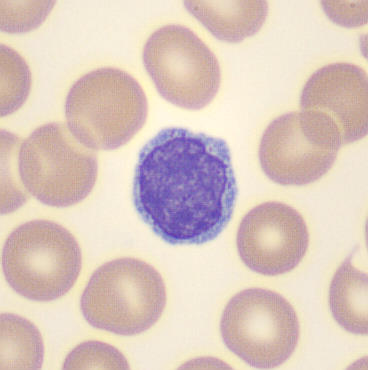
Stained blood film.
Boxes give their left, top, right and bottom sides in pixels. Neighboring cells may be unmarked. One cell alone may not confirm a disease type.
Chronic lymphocytic leukemia cell: left=129, top=122, right=242, bottom=249